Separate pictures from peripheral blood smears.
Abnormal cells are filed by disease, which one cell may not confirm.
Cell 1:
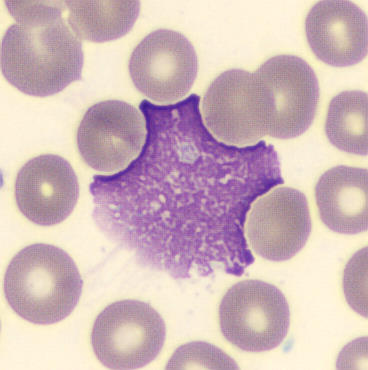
Lysed cell.
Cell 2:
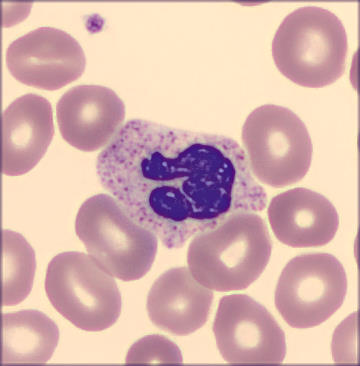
Neutrophil.